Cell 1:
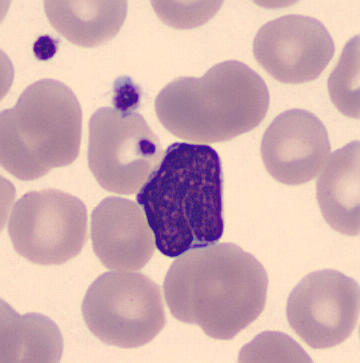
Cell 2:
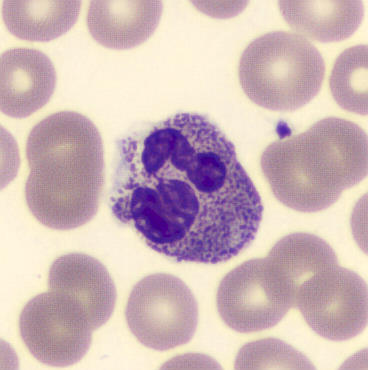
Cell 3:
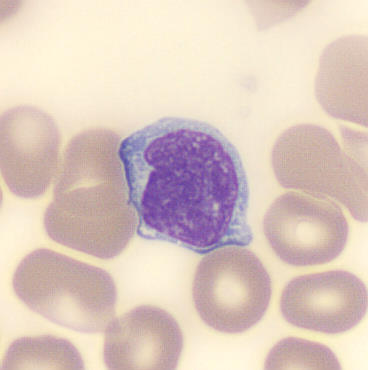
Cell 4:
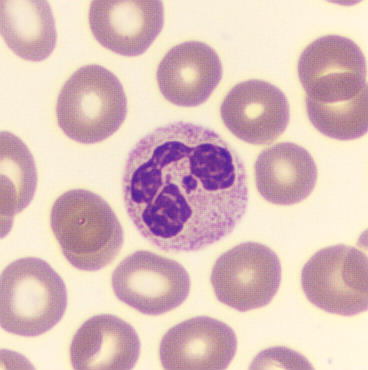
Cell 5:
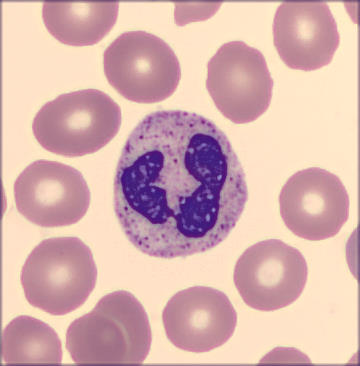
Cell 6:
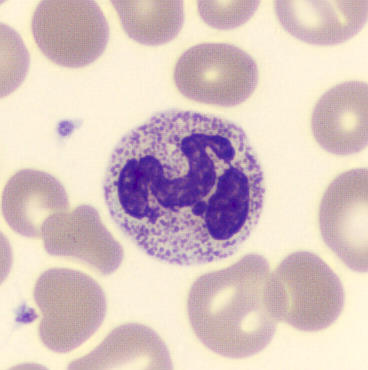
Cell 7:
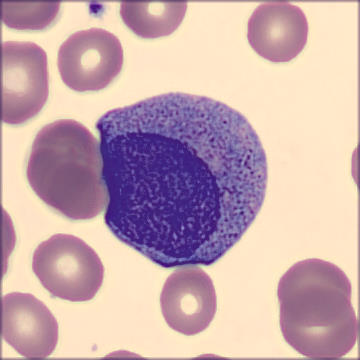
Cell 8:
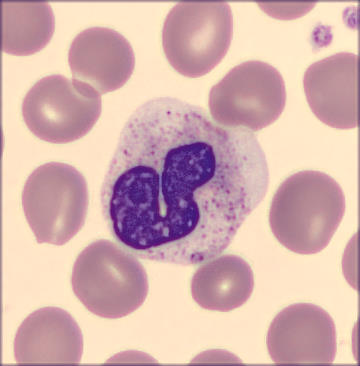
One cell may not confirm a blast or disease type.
Cells from blood smears; they may come from different patients.
Cell 1: chronic lymphocytic leukemia cell
Cell 2: neutrophil
Cell 3: hyperbasophilic/activated lymphocyte
Cell 4: neutrophil
Cell 5: neutrophil
Cell 6: neutrophil
Cell 7: acute promyelocytic leukemia (AML-M3) cell
Cell 8: neutrophil